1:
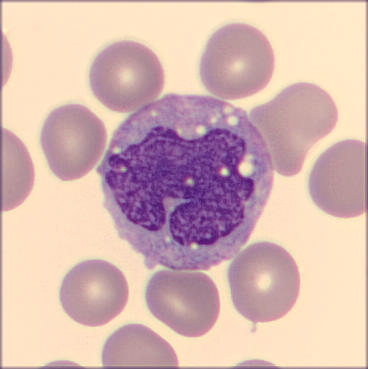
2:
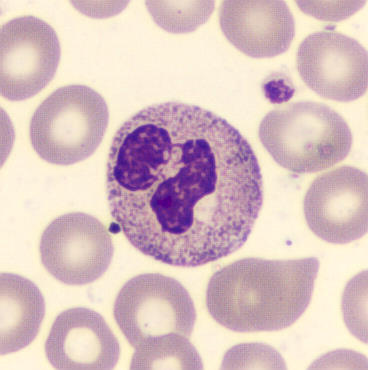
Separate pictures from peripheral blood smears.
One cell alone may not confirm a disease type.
1: monocyte
2: neutrophil